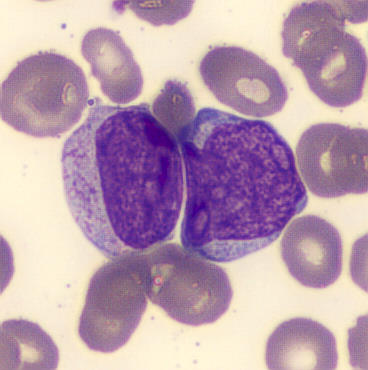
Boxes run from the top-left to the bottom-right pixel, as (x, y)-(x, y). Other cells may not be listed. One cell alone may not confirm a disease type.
Peripheral blood smear.
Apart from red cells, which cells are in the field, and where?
Monoblast: (59, 97)-(185, 254)
Monoblast: (175, 106)-(307, 265)